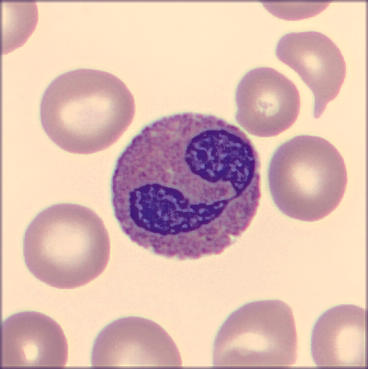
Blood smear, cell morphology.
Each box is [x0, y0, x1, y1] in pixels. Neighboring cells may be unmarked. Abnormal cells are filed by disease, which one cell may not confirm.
[109, 110, 263, 262]: eosinophil